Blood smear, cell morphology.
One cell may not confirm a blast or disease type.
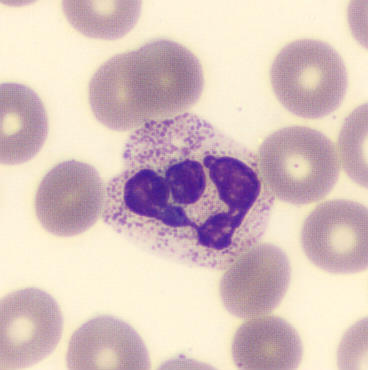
Neutrophil.